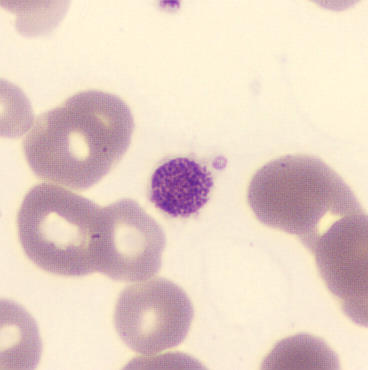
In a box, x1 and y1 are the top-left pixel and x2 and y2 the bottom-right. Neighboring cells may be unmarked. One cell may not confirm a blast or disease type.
Microscope photo of a blood film.
Giant platelet: x1=134 y1=145 x2=224 y2=217